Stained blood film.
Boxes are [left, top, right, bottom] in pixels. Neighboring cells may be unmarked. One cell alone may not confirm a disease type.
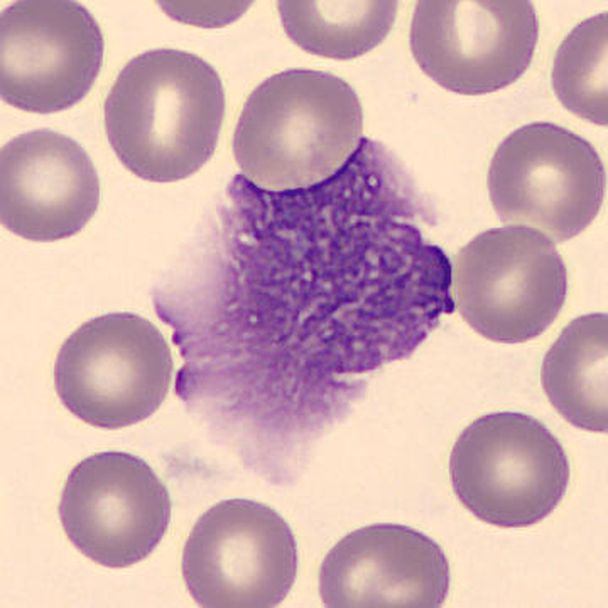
Lysed cell: [150, 137, 450, 488]